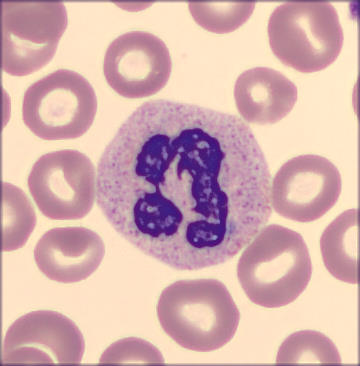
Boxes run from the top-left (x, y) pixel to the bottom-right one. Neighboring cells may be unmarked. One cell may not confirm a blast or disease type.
Blood smear, cell morphology.
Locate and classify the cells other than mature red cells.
Neutrophil: (92, 97) to (272, 273)